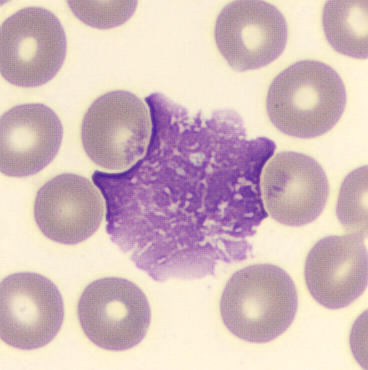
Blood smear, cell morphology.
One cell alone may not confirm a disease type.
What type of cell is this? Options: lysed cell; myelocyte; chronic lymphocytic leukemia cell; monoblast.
The cell is a lysed cell.